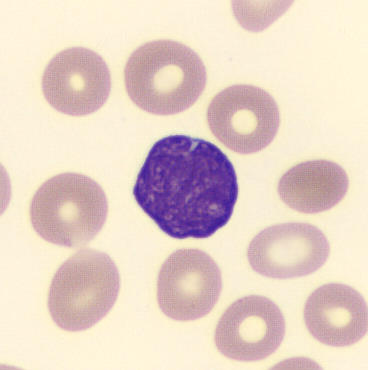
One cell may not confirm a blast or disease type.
Stained blood film.
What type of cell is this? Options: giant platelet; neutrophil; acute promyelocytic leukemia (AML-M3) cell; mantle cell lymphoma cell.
The cell is a mantle cell lymphoma cell.